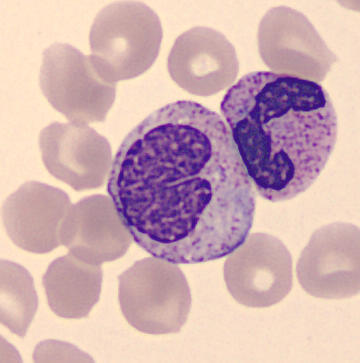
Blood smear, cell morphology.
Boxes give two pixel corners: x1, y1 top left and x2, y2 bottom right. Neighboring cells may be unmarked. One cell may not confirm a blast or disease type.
x1=106 y1=99 x2=256 y2=266: metamyelocyte